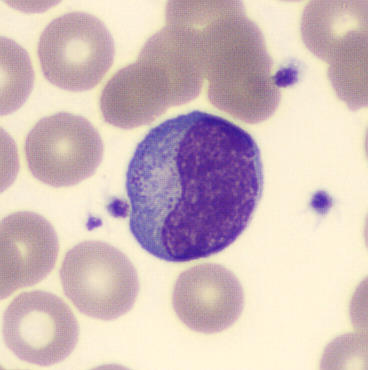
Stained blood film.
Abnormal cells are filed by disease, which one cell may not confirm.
Classified as a hyperbasophilic/activated lymphocyte.